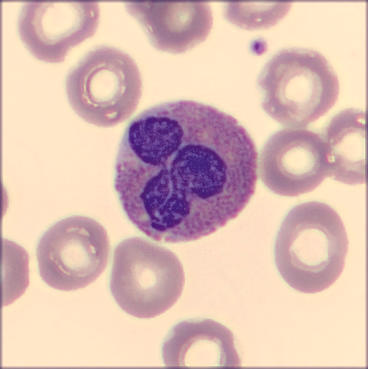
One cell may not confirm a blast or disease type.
Microscope photo of a blood film.
Eosinophil.